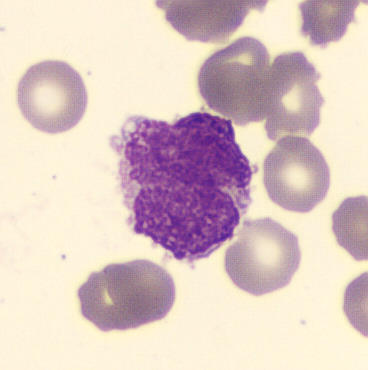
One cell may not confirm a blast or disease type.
Peripheral blood smear.
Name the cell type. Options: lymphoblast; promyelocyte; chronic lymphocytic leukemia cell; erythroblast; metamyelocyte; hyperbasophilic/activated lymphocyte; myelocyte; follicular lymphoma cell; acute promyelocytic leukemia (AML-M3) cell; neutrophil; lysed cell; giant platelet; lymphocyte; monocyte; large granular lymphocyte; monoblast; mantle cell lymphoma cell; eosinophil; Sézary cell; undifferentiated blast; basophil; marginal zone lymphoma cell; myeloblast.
Acute promyelocytic leukemia (AML-M3) cell.